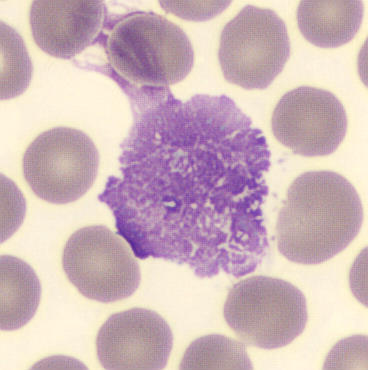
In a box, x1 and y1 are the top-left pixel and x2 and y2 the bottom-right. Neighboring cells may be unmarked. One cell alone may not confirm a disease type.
Microscope photo of a blood film.
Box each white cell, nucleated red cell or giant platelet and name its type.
Lysed cell: x1=97 y1=91 x2=275 y2=280